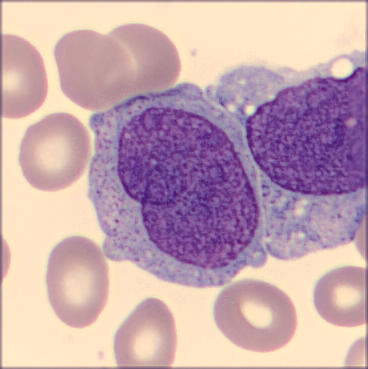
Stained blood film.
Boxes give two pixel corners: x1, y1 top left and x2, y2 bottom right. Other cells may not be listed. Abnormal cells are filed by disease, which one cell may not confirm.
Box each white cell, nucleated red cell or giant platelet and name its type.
Monoblast: x1=84 y1=67 x2=344 y2=291
Monoblast: x1=235 y1=58 x2=361 y2=239